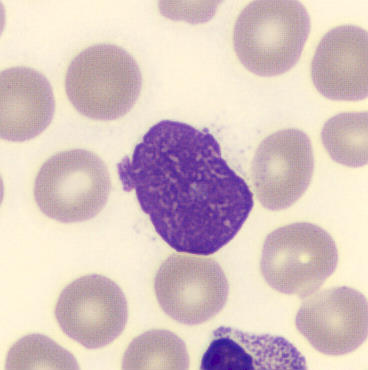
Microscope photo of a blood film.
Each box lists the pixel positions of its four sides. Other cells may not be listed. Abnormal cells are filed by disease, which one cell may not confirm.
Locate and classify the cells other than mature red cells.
Lysed cell: left=117, top=117, right=255, bottom=258